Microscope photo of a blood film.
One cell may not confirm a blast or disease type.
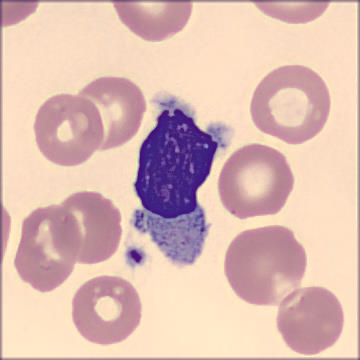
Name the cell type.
Large granular lymphocyte.